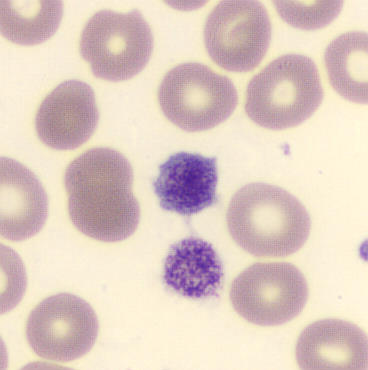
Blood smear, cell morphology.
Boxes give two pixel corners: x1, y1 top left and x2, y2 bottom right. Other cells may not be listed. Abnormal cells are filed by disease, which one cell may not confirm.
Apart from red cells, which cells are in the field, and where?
Giant platelet: x1=151 y1=150 x2=224 y2=215
Giant platelet: x1=159 y1=235 x2=223 y2=301